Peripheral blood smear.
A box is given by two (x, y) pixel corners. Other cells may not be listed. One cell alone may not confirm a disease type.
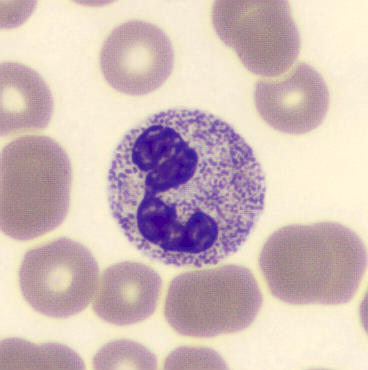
Neutrophil: (103, 105)-(269, 269)